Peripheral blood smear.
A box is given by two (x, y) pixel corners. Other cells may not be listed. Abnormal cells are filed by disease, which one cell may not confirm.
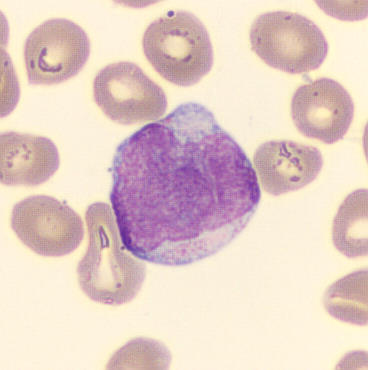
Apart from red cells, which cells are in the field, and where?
Acute promyelocytic leukemia (AML-M3) cell: (106, 101)-(264, 270)